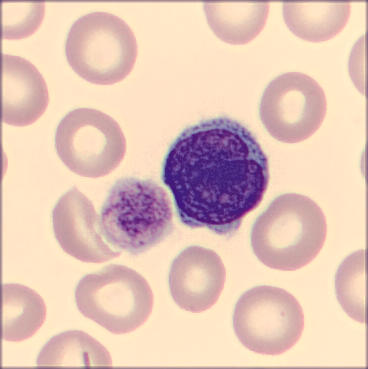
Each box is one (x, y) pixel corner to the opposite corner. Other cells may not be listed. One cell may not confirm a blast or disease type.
Stained blood film.
Giant platelet: (83, 157) to (165, 258)
Sézary cell: (160, 115) to (269, 236)